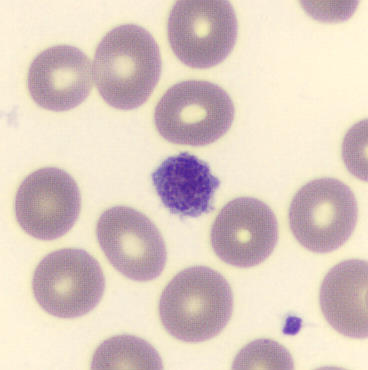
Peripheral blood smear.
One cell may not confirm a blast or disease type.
Cell type: giant platelet.